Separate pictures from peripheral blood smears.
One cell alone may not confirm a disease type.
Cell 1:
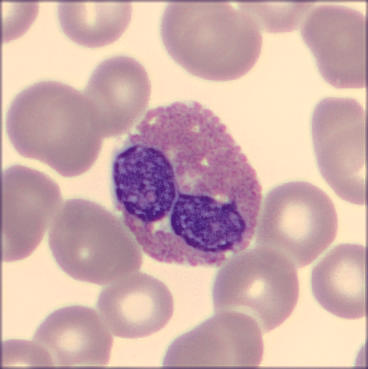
Eosinophil.
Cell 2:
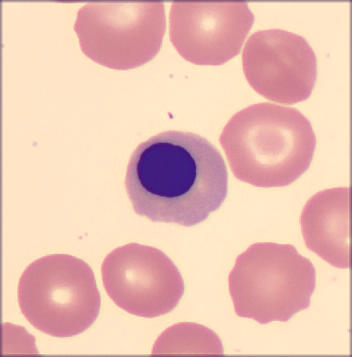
Erythroblast.
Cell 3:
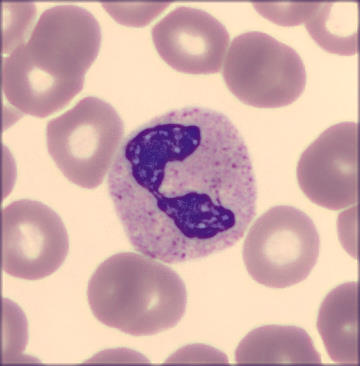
Neutrophil.